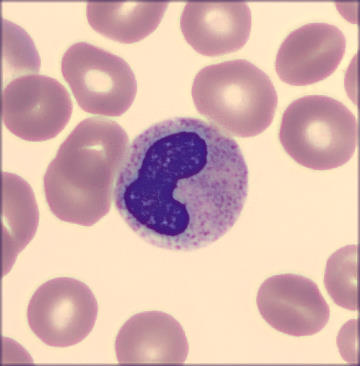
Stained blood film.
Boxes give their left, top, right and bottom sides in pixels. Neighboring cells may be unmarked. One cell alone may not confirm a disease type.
Neutrophil: left=114, top=113, right=251, bottom=252